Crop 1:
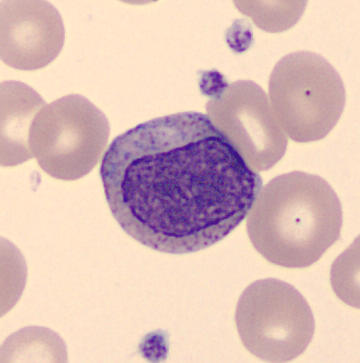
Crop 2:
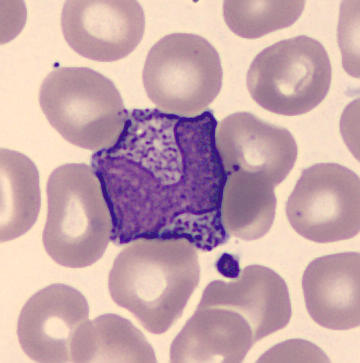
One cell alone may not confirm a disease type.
Separate pictures from peripheral blood smears.
Crop 1: myelocyte
Crop 2: metamyelocyte